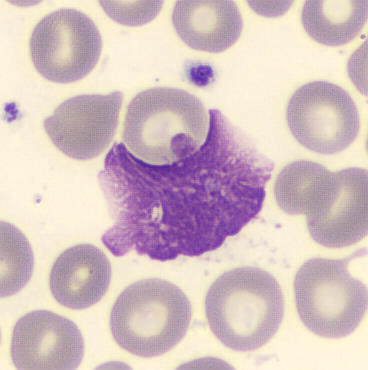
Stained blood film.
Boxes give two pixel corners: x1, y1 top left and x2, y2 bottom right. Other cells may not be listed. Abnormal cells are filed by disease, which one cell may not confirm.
Lysed cell: x1=97 y1=95 x2=269 y2=262